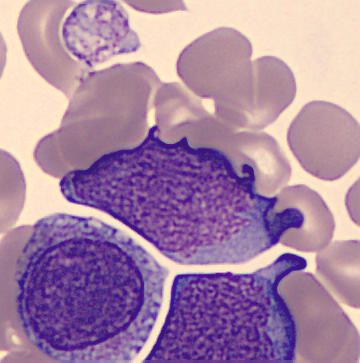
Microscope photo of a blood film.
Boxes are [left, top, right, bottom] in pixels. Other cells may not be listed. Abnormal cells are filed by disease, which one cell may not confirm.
Myelocyte: [11, 200, 141, 356]
Myeloblast: [100, 117, 264, 269]